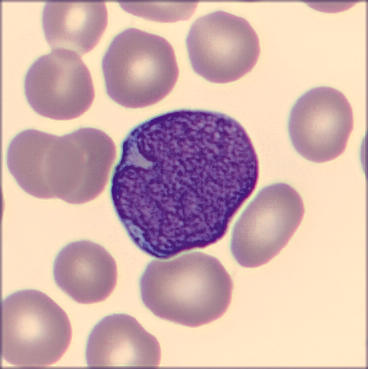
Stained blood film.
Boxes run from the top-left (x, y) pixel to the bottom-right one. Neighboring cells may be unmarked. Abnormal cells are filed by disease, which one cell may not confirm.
Myeloblast: (109, 106) to (259, 257)